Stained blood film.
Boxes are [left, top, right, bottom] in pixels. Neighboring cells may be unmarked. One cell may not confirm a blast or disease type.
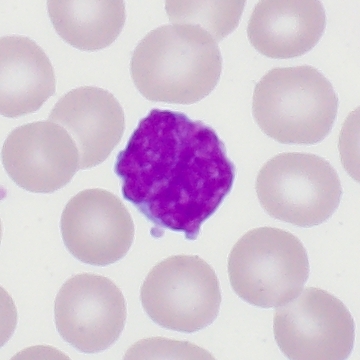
Follicular lymphoma cell: [113, 103, 237, 239]